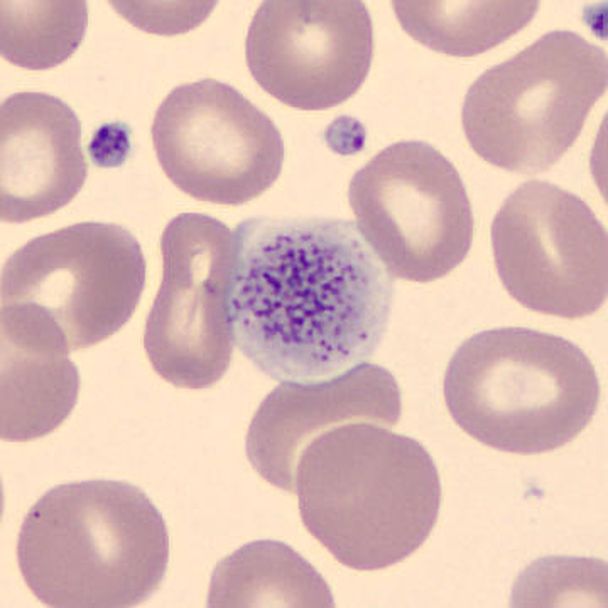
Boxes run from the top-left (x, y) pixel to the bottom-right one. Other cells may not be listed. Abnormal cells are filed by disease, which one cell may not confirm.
Peripheral blood smear.
Giant platelet: (231, 216) to (393, 383)